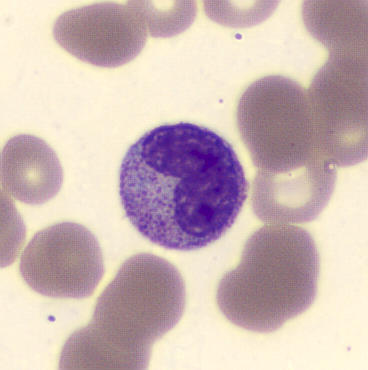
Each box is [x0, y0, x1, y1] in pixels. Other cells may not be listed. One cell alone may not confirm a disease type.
Stained blood film.
Metamyelocyte: [113, 118, 249, 254]